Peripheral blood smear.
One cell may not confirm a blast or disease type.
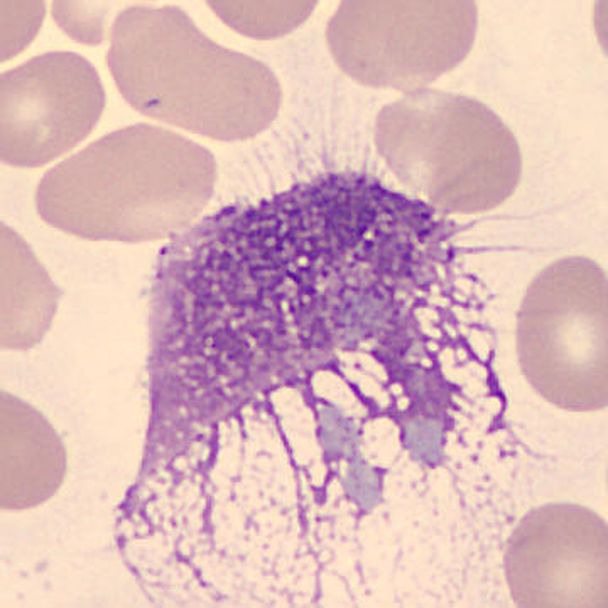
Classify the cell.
The cell is a lysed cell.